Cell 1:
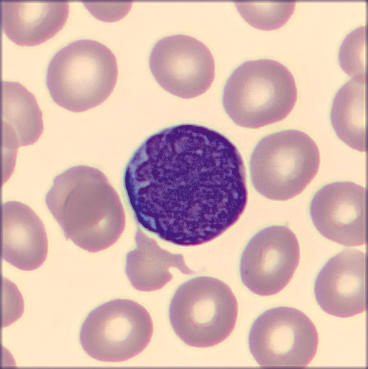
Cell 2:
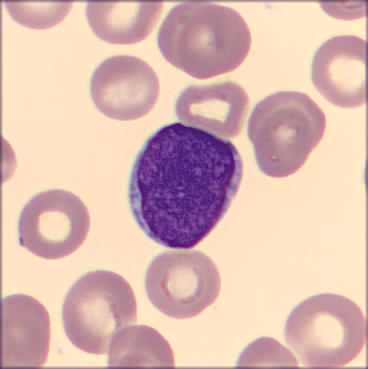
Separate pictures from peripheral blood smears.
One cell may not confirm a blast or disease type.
Cell 1: lymphoblast
Cell 2: lymphoblast